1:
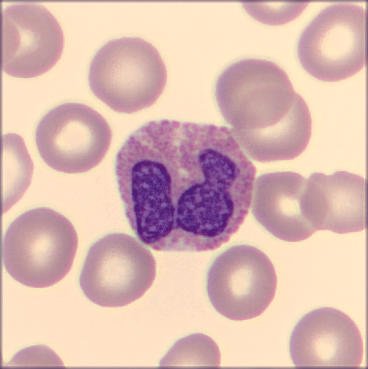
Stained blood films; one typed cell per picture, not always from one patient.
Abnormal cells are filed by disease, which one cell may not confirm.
Eosinophil.
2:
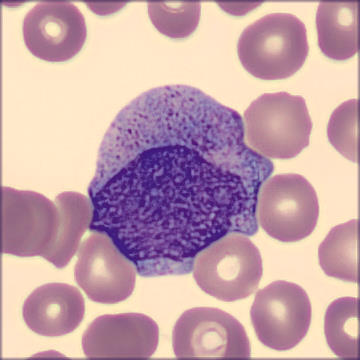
Acute promyelocytic leukemia (AML-M3) cell.
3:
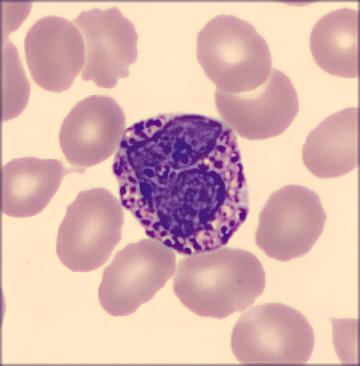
Basophil.
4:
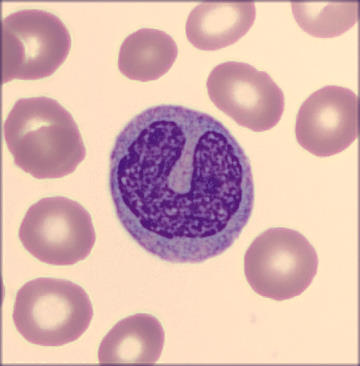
Monocyte.